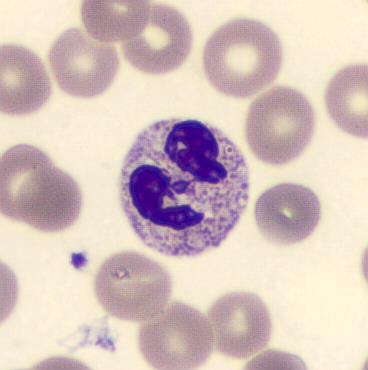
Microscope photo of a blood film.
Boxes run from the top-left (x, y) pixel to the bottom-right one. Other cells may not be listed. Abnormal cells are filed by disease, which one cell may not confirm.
Neutrophil: (116, 115) to (252, 260)